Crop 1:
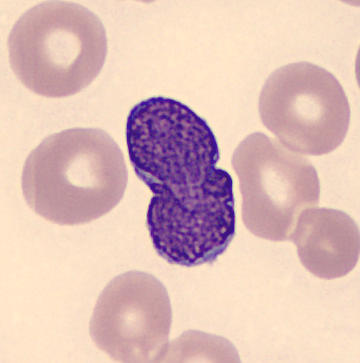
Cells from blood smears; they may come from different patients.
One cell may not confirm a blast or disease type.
Lysed cell.
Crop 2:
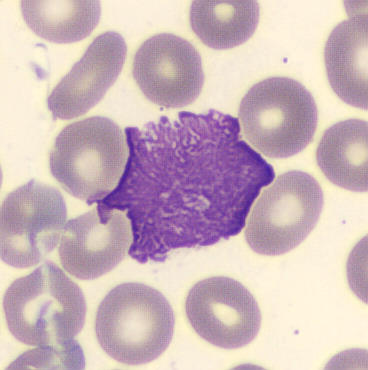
Lysed cell.
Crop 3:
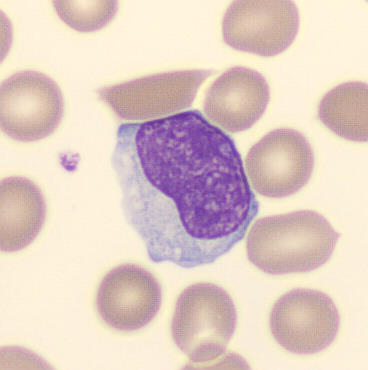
Hyperbasophilic/activated lymphocyte.
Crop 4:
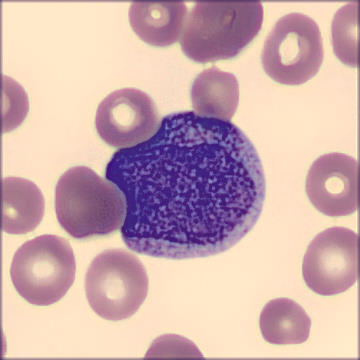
Acute promyelocytic leukemia (AML-M3) cell.
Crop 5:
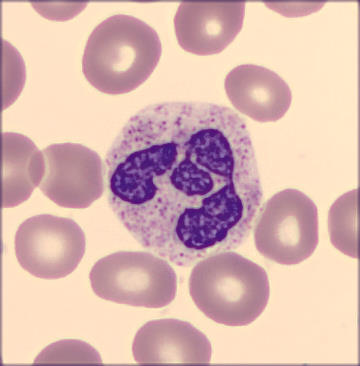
Neutrophil.
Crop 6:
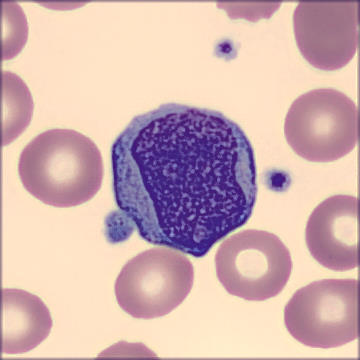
Myeloblast.
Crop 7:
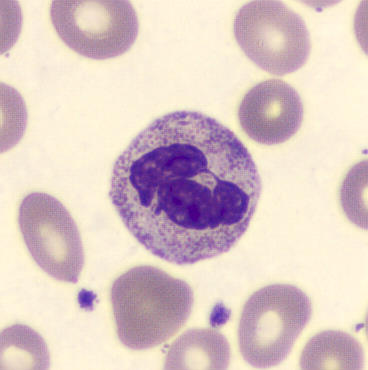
Neutrophil.
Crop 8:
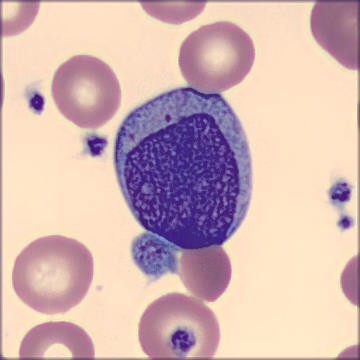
Myeloblast.